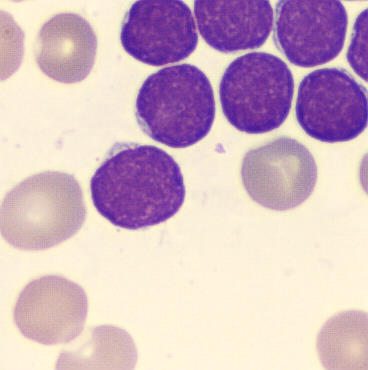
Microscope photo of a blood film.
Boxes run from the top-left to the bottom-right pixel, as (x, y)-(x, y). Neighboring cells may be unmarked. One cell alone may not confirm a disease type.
Follicular lymphoma cell: (89, 140)-(187, 232)
Follicular lymphoma cell: (103, 0)-(195, 60)
Follicular lymphoma cell: (127, 64)-(217, 141)
Follicular lymphoma cell: (211, 42)-(291, 141)
Follicular lymphoma cell: (296, 37)-(368, 146)
5 cells are marked: follicular lymphoma cell (5).